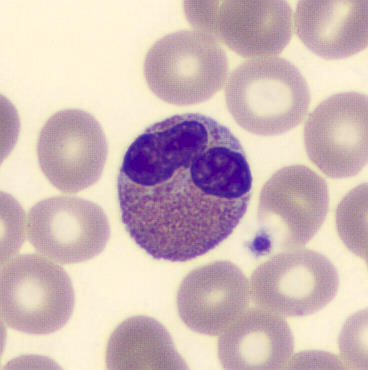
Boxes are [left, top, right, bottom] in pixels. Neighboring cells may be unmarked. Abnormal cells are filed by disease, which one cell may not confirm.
Microscope photo of a blood film.
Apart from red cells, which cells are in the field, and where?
Eosinophil: [113, 111, 254, 263]